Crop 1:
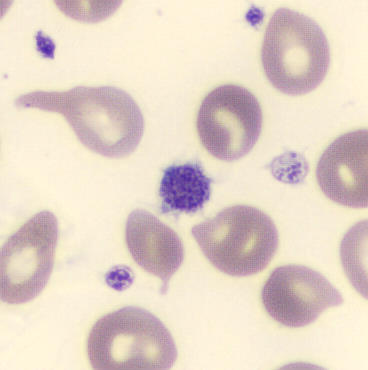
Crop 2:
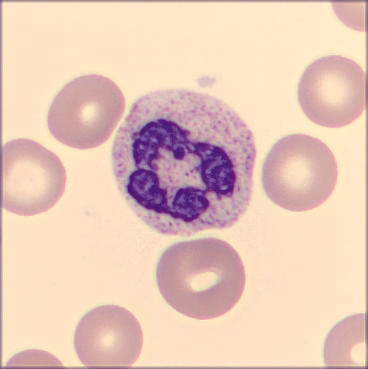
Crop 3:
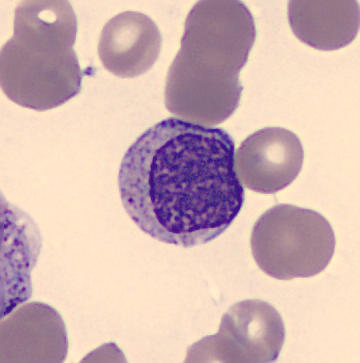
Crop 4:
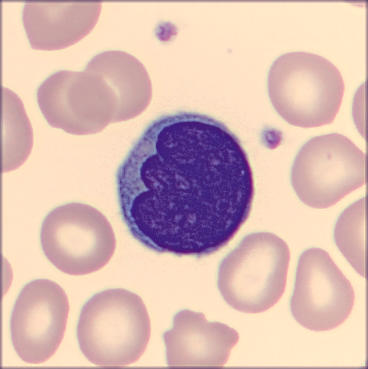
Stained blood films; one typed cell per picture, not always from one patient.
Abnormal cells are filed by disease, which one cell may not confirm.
Crop 1: giant platelet
Crop 2: neutrophil
Crop 3: myelocyte
Crop 4: Sézary cell